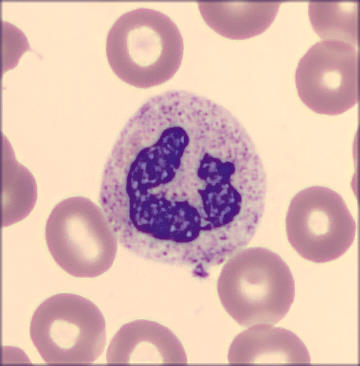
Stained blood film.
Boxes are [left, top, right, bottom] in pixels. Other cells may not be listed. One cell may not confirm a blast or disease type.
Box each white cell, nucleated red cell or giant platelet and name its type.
Neutrophil: [99, 87, 265, 276]